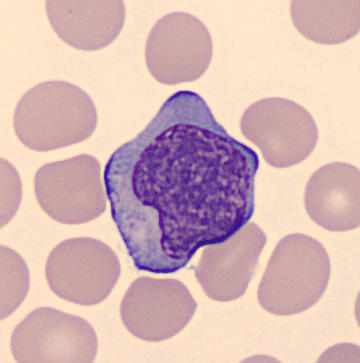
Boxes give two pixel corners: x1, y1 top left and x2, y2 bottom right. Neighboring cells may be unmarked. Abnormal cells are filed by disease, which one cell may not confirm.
Microscope photo of a blood film.
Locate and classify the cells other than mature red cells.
Hyperbasophilic/activated lymphocyte: x1=102 y1=89 x2=259 y2=275